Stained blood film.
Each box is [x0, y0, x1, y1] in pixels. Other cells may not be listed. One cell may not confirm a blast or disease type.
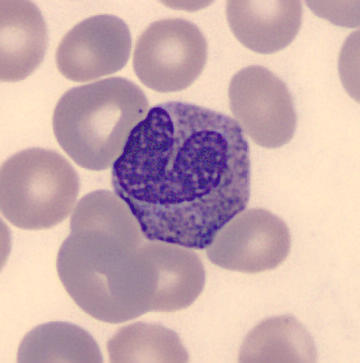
Metamyelocyte: [110, 98, 252, 250]